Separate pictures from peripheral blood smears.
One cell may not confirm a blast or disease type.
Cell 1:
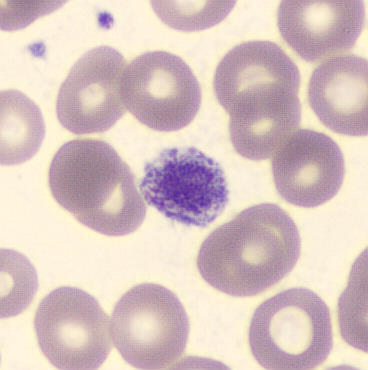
Giant platelet.
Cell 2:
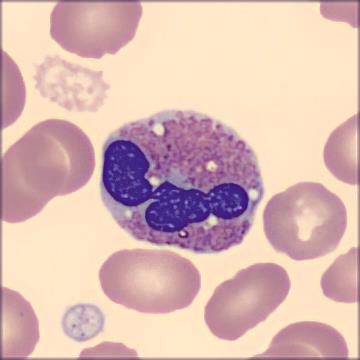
Eosinophil.
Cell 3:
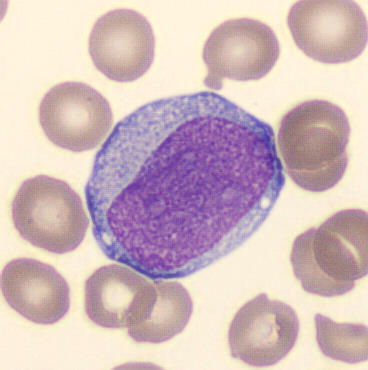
Monoblast.
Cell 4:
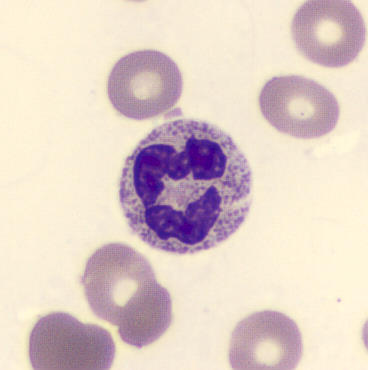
Neutrophil.